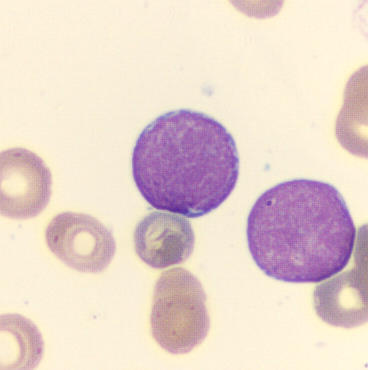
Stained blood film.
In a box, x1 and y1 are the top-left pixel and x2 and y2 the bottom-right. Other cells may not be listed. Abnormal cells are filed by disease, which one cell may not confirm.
Lymphoblast: x1=129 y1=104 x2=242 y2=220
Lymphoblast: x1=235 y1=183 x2=346 y2=294